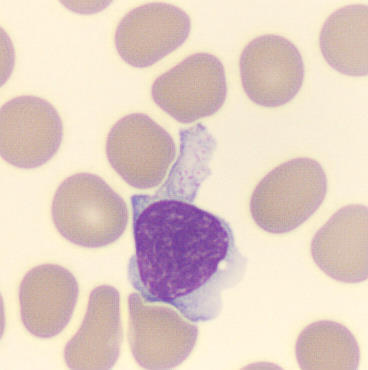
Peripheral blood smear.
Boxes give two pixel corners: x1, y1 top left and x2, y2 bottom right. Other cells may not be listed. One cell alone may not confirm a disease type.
Large granular lymphocyte: x1=128 y1=193 x2=244 y2=322